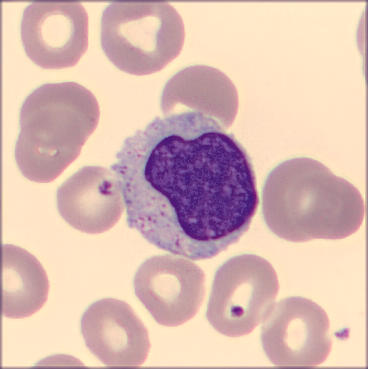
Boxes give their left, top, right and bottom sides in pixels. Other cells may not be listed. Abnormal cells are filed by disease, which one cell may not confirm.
Stained blood film.
Large granular lymphocyte: left=114, top=111, right=259, bottom=261